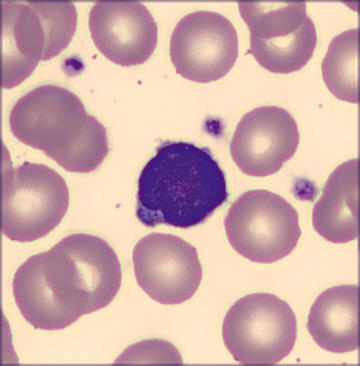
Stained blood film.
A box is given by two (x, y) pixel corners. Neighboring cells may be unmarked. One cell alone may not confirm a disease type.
Large granular lymphocyte: (133, 137)-(229, 229)